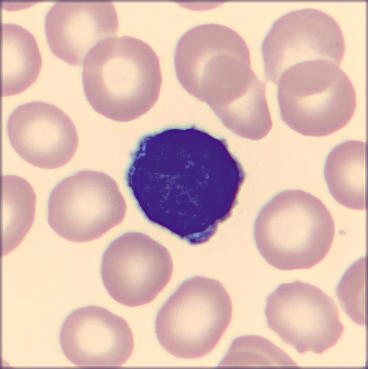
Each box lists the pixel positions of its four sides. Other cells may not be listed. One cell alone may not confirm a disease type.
Microscope photo of a blood film.
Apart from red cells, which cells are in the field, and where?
Sézary cell: left=125, top=123, right=245, bottom=244